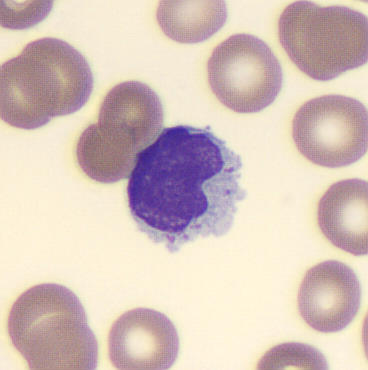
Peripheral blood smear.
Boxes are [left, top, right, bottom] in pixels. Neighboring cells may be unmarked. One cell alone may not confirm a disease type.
Large granular lymphocyte: [125, 121, 246, 251]